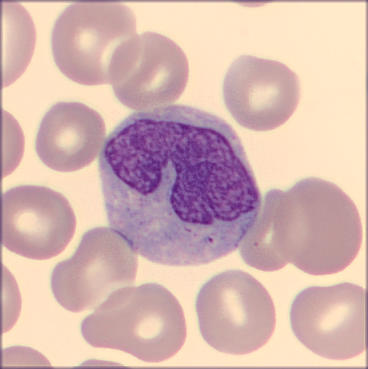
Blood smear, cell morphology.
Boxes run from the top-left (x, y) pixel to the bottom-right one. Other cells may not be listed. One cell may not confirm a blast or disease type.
Monocyte: (96, 103) to (261, 269)